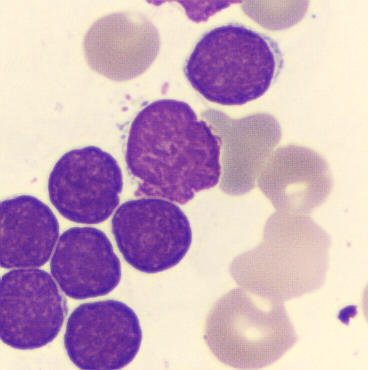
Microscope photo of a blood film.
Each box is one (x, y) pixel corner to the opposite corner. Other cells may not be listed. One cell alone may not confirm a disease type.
Follicular lymphoma cell: (47, 142) to (123, 224)
Follicular lymphoma cell: (51, 226) to (121, 299)
Follicular lymphoma cell: (62, 300) to (144, 368)
Follicular lymphoma cell: (112, 196) to (191, 272)
Lysed cell: (123, 97) to (220, 205)
Follicular lymphoma cell: (183, 23) to (280, 106)
6 cells are marked: follicular lymphoma cell (5) and lysed cell (1).